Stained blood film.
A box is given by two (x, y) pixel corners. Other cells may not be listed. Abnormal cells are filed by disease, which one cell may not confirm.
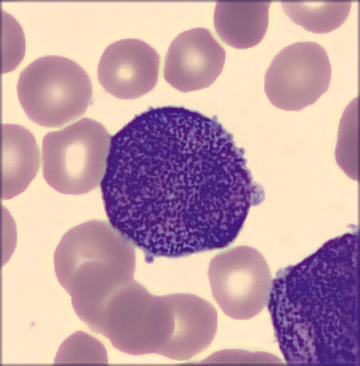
(98, 104)-(257, 258): acute promyelocytic leukemia (AML-M3) cell
(266, 228)-(360, 365): acute promyelocytic leukemia (AML-M3) cell